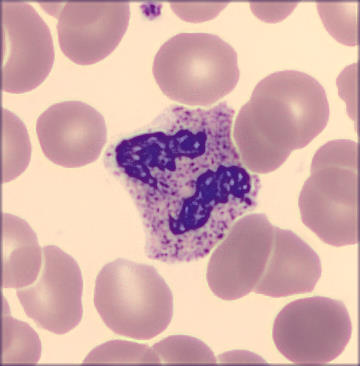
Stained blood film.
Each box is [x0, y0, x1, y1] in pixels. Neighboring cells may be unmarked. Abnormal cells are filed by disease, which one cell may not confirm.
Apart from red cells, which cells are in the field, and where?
Neutrophil: [109, 102, 259, 264]